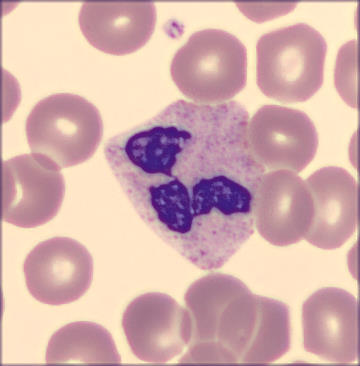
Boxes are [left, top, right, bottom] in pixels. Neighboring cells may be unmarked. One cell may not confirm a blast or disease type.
Blood smear, cell morphology.
[103, 98, 264, 272]: neutrophil